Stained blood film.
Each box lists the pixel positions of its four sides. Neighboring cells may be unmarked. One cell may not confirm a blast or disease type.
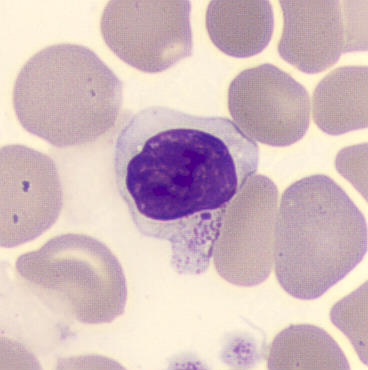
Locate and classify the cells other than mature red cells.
Large granular lymphocyte: left=112, top=103, right=259, bottom=277